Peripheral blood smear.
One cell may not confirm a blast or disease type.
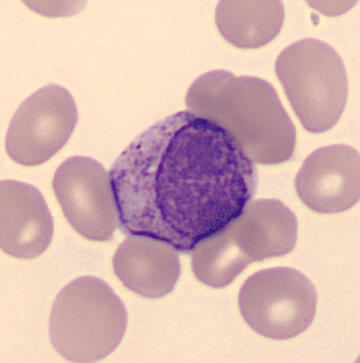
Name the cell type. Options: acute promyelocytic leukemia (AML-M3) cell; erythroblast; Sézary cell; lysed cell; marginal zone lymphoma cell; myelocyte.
Myelocyte.